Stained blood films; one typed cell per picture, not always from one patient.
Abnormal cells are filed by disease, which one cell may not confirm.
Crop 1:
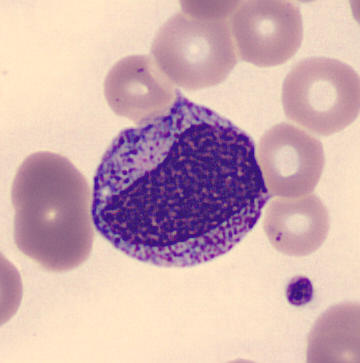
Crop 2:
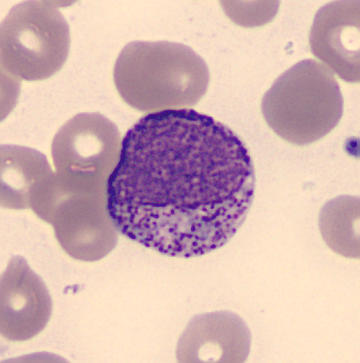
Crop 1: promyelocyte
Crop 2: myelocyte